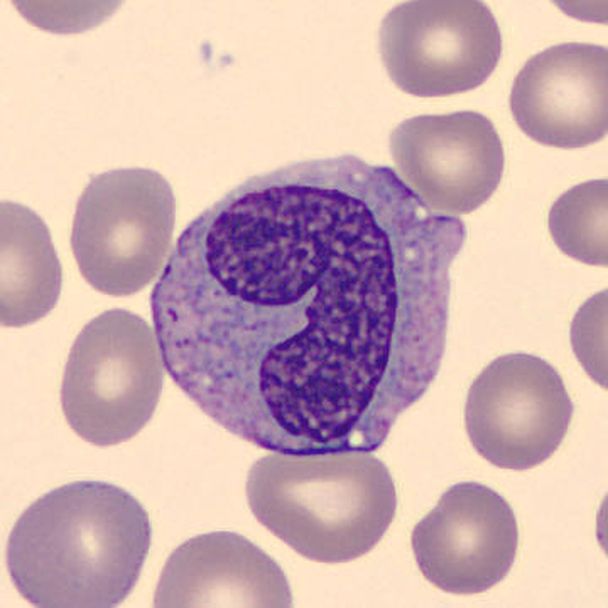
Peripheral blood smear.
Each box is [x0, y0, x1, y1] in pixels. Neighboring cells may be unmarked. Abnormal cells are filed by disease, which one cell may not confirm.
Monocyte: [148, 148, 463, 462]